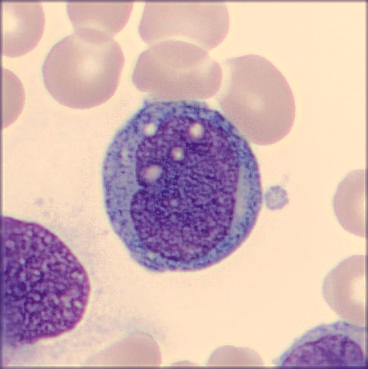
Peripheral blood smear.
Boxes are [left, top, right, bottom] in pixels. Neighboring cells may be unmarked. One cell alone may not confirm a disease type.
3 cells are marked: monoblast (2) and lysed cell (1).
Lysed cell: [0, 209, 90, 365]
Monoblast: [97, 97, 263, 276]
Monoblast: [263, 319, 365, 367]